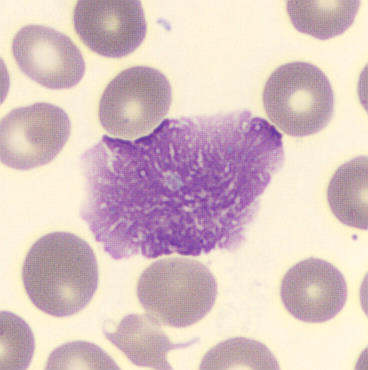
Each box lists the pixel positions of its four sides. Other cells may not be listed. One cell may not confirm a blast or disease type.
Peripheral blood smear.
Lysed cell: left=79, top=107, right=282, bottom=263